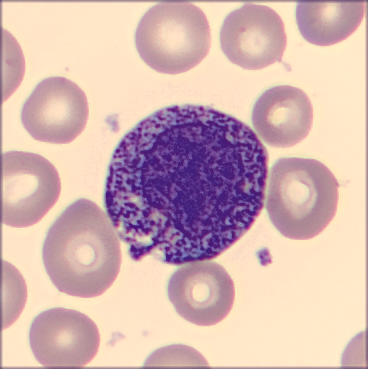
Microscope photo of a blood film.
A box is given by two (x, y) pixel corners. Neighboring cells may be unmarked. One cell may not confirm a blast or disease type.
(103, 101)-(270, 265): myelocyte